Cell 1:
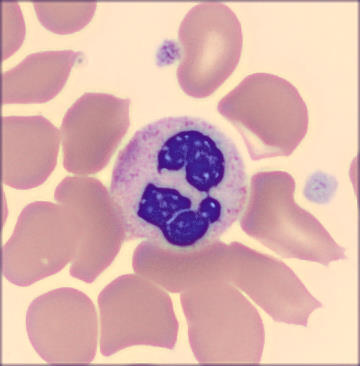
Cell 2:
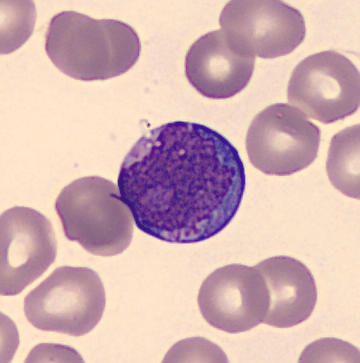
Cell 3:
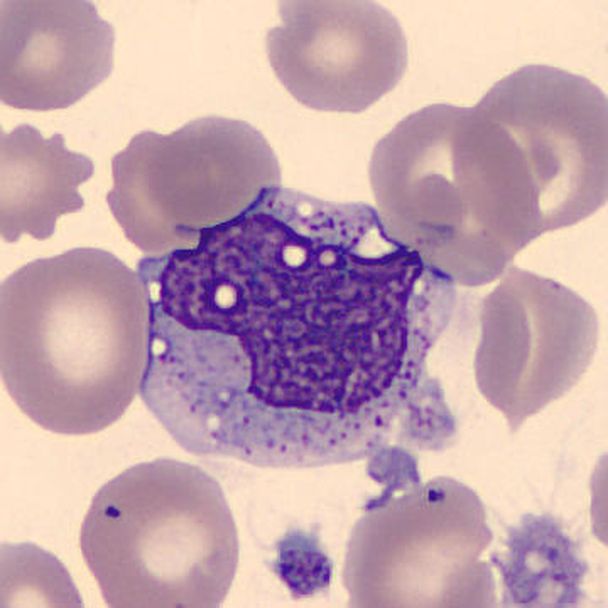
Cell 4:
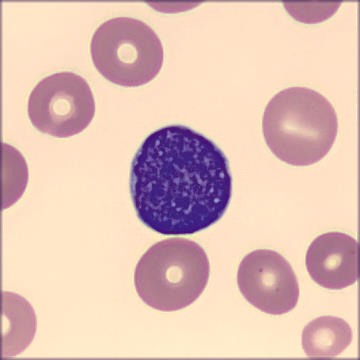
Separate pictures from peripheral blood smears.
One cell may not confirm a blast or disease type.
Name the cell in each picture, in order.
Cell 1: neutrophil
Cell 2: lymphoblast
Cell 3: monocyte
Cell 4: lymphoblast